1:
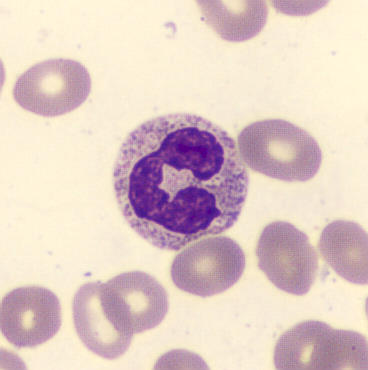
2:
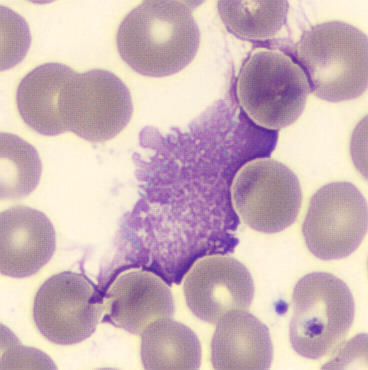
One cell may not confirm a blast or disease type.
Separate pictures from peripheral blood smears.
1: neutrophil
2: lysed cell